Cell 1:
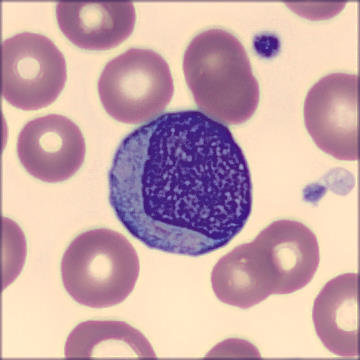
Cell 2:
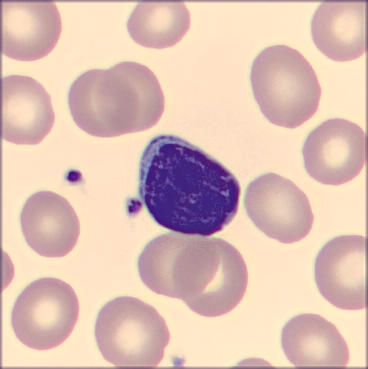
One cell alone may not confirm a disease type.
Stained blood films; one typed cell per picture, not always from one patient.
Cell 1: myeloblast
Cell 2: chronic lymphocytic leukemia cell